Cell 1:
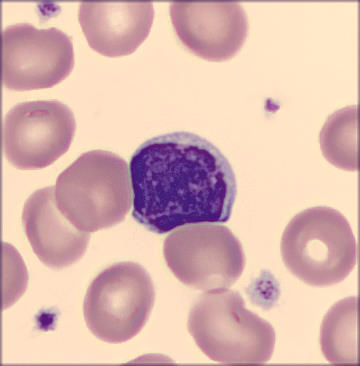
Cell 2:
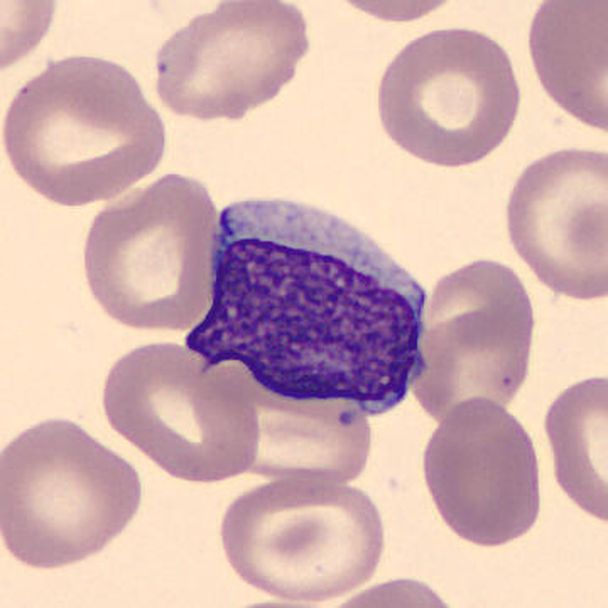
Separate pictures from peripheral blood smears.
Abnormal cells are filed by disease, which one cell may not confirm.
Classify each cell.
Cell 1: chronic lymphocytic leukemia cell
Cell 2: undifferentiated blast